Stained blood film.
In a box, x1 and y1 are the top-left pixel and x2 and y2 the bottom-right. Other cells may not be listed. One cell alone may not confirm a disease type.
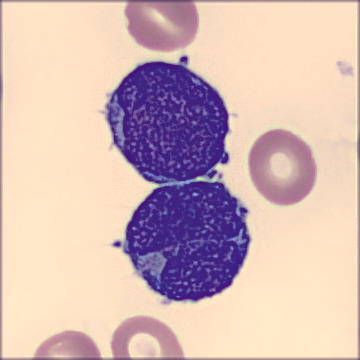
x1=103 y1=57 x2=232 y2=186: undifferentiated blast
x1=122 y1=177 x2=253 y2=306: undifferentiated blast